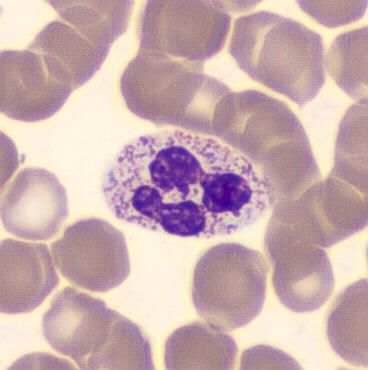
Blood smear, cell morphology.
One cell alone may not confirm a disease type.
Neutrophil.